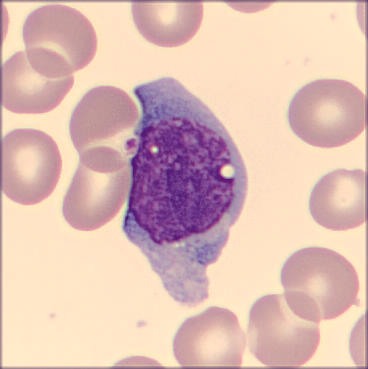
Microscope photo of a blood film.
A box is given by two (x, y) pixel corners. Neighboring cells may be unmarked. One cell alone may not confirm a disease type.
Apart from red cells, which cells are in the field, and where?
Hyperbasophilic/activated lymphocyte: (121, 77)-(248, 307)